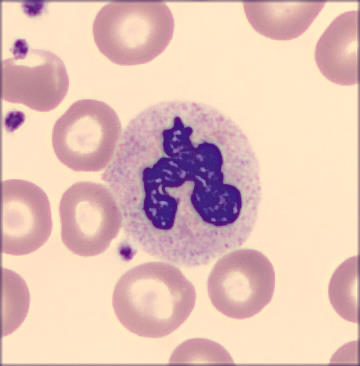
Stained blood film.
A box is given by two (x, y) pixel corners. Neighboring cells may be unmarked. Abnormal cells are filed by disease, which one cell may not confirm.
(103, 99)-(262, 269): neutrophil